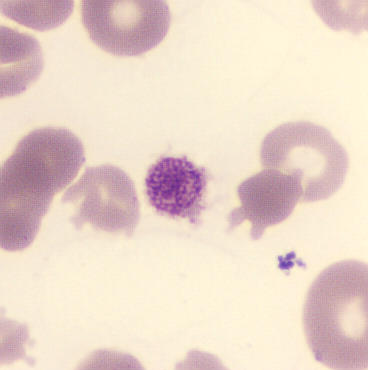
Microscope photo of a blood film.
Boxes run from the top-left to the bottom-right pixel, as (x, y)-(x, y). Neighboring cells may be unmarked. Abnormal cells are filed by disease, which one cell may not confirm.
Giant platelet: (123, 142)-(210, 217)